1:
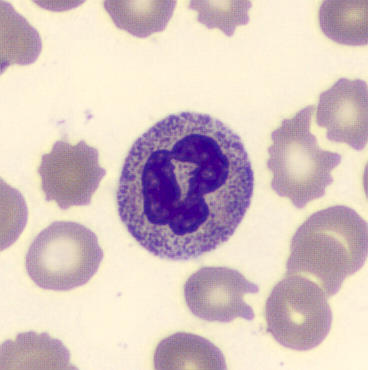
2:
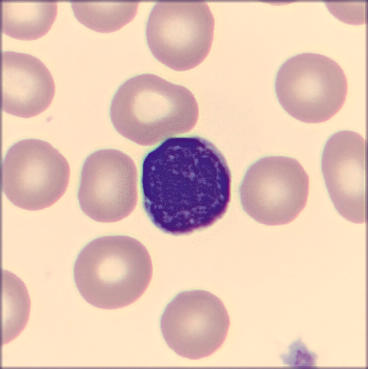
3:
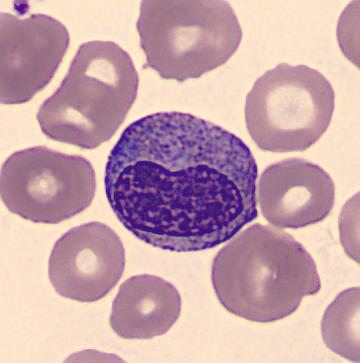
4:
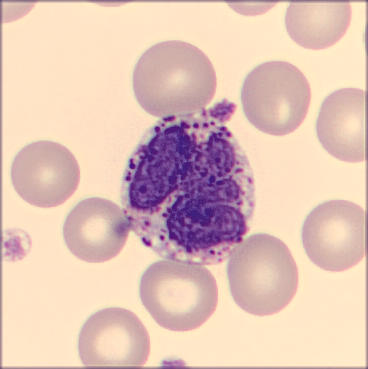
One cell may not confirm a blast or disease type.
Separate pictures from peripheral blood smears.
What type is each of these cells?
1: neutrophil
2: chronic lymphocytic leukemia cell
3: large granular lymphocyte
4: basophil